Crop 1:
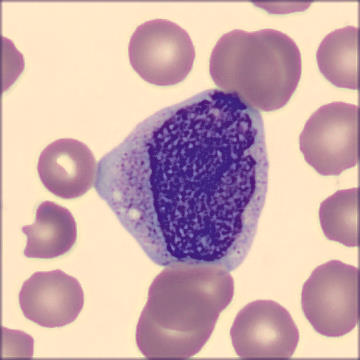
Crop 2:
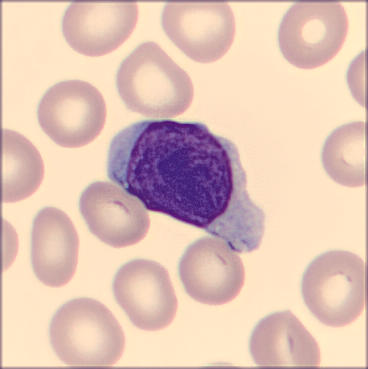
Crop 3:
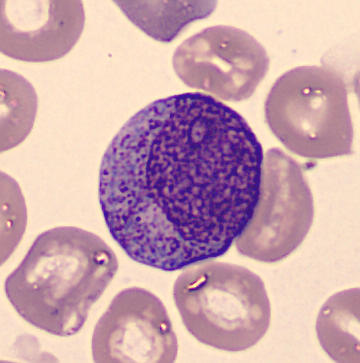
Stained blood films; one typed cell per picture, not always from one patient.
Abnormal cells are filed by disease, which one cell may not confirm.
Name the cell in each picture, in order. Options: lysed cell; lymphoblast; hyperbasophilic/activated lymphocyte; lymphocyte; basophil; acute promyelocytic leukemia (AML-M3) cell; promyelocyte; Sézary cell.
Crop 1: acute promyelocytic leukemia (AML-M3) cell
Crop 2: Sézary cell
Crop 3: promyelocyte